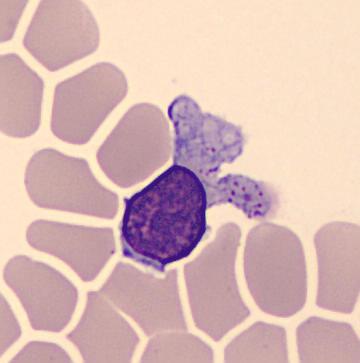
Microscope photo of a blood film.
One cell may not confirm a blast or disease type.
Large granular lymphocyte.